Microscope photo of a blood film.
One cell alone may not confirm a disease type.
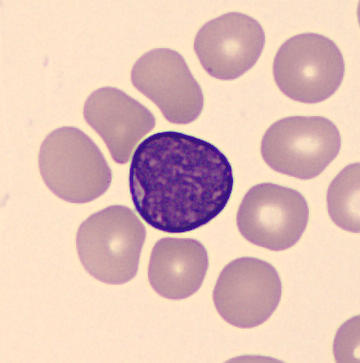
Lymphoblast.